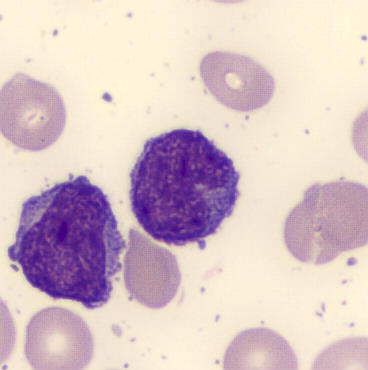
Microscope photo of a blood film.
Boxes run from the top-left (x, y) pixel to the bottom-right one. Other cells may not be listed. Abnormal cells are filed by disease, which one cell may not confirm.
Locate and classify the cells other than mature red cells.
Lymphoblast: (6, 174) to (127, 309)
Lymphoblast: (127, 124) to (243, 249)